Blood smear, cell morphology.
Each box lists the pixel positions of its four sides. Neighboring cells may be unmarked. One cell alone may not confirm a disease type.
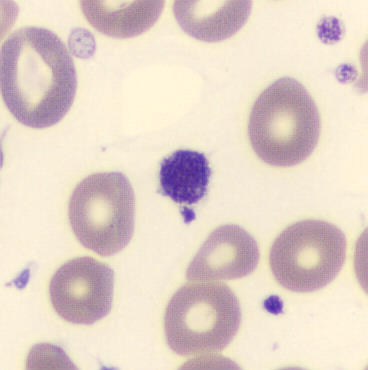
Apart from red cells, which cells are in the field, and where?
Giant platelet: left=155, top=146, right=213, bottom=203